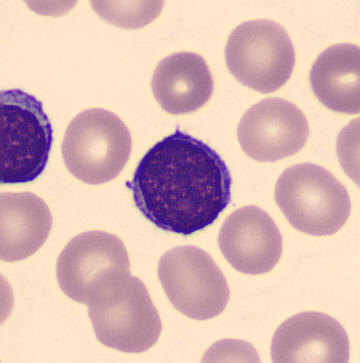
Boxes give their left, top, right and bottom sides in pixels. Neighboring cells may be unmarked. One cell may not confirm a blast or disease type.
Peripheral blood smear.
Chronic lymphocytic leukemia cell: left=128, top=127, right=233, bottom=235